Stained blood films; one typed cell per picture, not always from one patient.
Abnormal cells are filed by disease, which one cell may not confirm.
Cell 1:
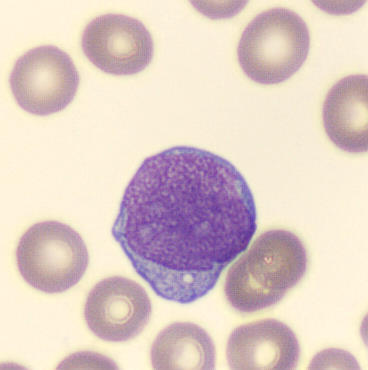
Undifferentiated blast.
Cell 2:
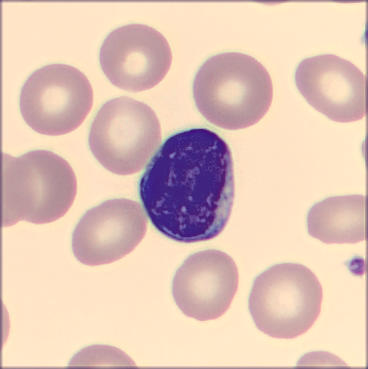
Chronic lymphocytic leukemia cell.
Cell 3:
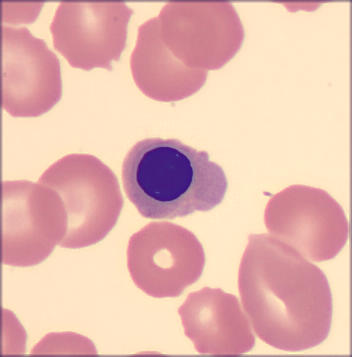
Erythroblast.